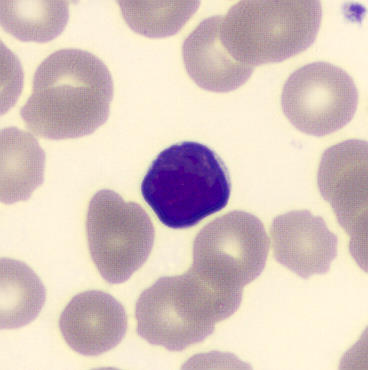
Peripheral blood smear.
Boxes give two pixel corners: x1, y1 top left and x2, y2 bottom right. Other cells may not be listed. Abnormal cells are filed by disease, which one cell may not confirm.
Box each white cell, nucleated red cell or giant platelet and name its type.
Chronic lymphocytic leukemia cell: x1=139 y1=137 x2=233 y2=229